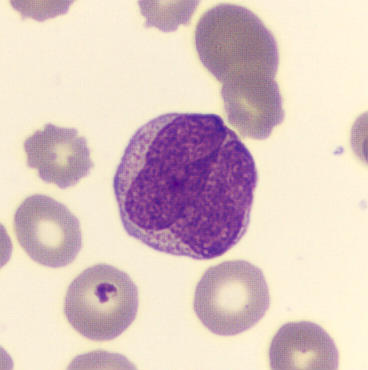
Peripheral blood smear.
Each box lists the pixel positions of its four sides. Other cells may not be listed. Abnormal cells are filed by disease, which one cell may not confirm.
left=111, top=109, right=260, bottom=262: acute promyelocytic leukemia (AML-M3) cell